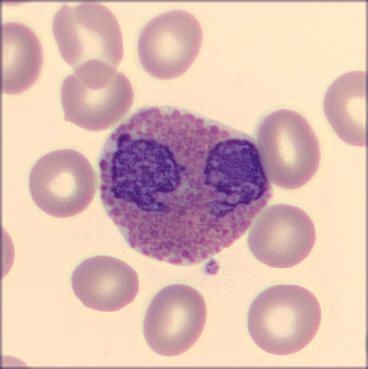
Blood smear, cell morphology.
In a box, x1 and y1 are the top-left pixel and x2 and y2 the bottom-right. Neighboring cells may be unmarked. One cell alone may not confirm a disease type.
x1=97 y1=105 x2=269 y2=268: eosinophil